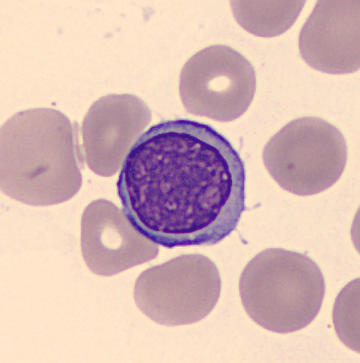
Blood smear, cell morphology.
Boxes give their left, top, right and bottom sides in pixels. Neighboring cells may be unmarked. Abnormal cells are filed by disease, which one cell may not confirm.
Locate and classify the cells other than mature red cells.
Chronic lymphocytic leukemia cell: left=117, top=116, right=248, bottom=251